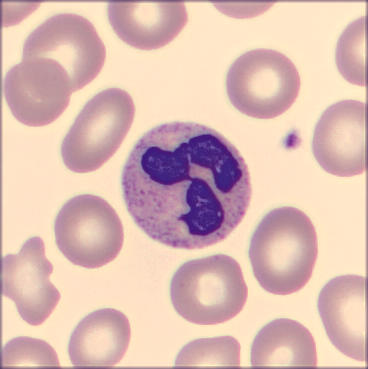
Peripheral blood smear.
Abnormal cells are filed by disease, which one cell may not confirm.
This is a neutrophil.